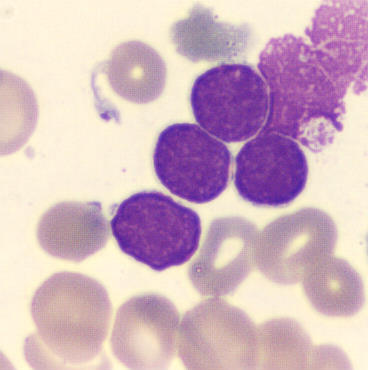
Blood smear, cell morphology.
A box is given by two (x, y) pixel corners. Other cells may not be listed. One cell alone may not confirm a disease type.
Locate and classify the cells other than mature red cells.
Follicular lymphoma cell: (109, 189)-(202, 271)
Follicular lymphoma cell: (151, 119)-(228, 202)
Follicular lymphoma cell: (186, 61)-(269, 142)
Follicular lymphoma cell: (229, 137)-(309, 195)
Lysed cell: (253, 7)-(368, 113)
5 cells are marked: follicular lymphoma cell (4) and lysed cell (1).